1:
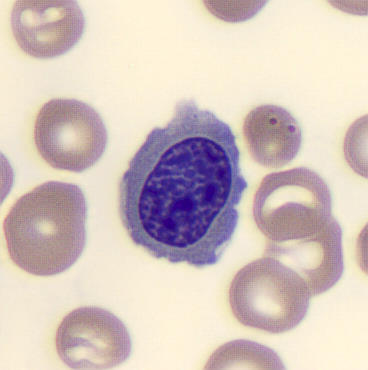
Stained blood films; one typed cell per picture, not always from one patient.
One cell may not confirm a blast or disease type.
Erythroblast.
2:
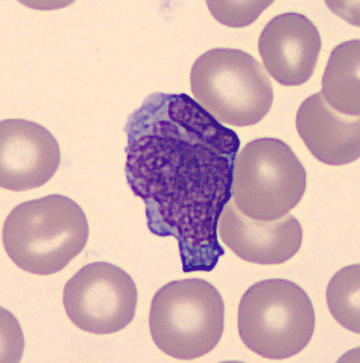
Lymphoblast.
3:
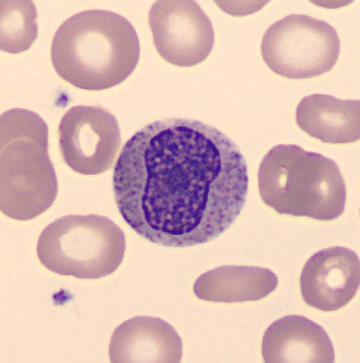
Metamyelocyte.